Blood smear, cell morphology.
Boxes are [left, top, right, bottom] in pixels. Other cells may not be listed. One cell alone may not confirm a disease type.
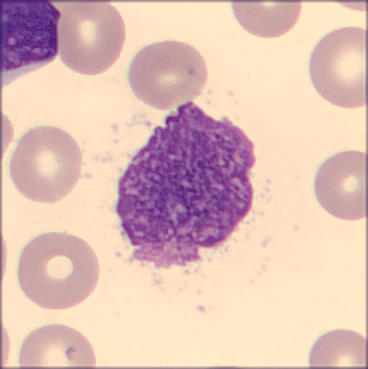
Lysed cell: [114, 103, 256, 269]